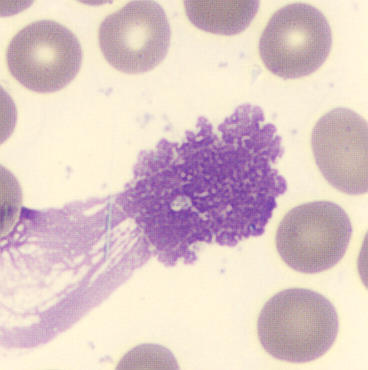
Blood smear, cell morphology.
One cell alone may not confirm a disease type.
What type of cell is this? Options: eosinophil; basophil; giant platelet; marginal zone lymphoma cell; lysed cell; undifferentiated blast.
Lysed cell.